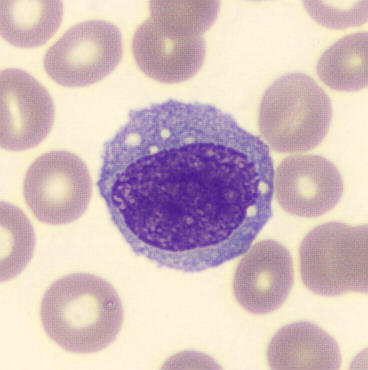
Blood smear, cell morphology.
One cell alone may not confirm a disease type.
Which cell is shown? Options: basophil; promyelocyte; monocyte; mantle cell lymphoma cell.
Monocyte.